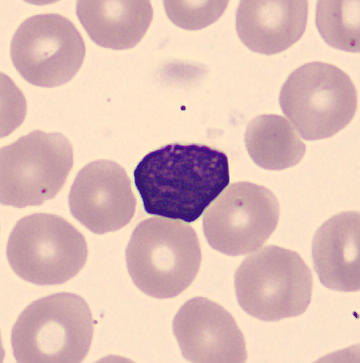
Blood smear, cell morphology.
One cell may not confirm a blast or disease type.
This is a follicular lymphoma cell.